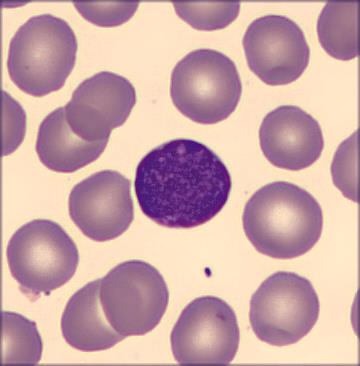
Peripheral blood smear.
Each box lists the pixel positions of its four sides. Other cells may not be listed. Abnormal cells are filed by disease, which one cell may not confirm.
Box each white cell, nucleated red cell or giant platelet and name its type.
Follicular lymphoma cell: left=132, top=135, right=232, bottom=230